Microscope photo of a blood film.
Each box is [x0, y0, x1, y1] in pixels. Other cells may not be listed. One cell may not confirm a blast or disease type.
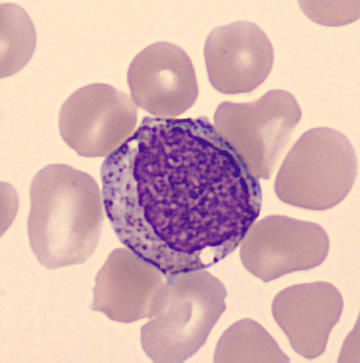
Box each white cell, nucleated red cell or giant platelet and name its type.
Myelocyte: [99, 114, 261, 274]